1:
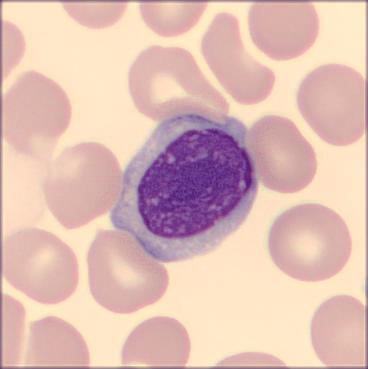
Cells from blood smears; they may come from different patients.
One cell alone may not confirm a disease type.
Lymphocyte.
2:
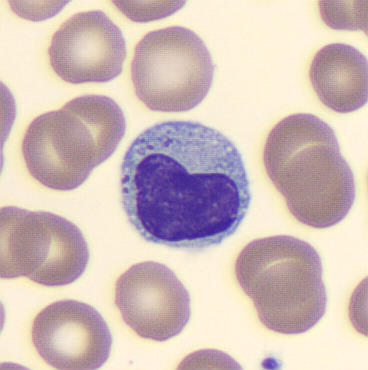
Large granular lymphocyte.
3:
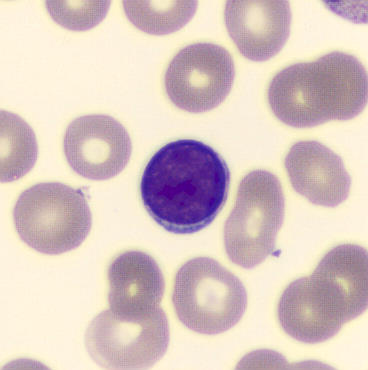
Chronic lymphocytic leukemia cell.
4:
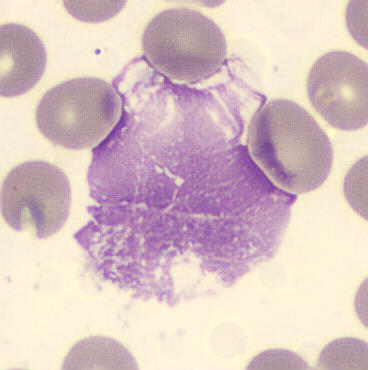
Lysed cell.
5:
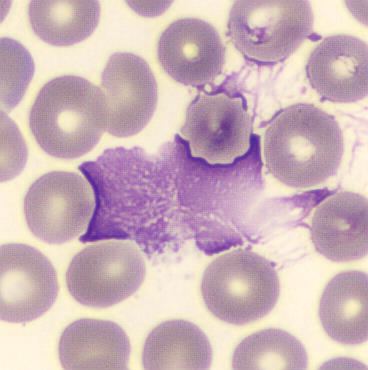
Lysed cell.
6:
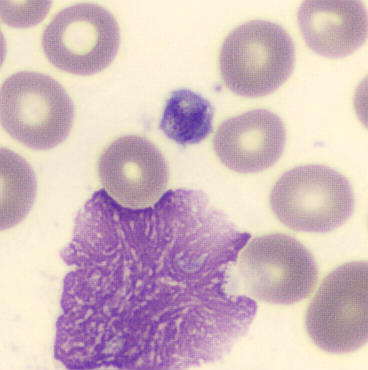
Lysed cell.
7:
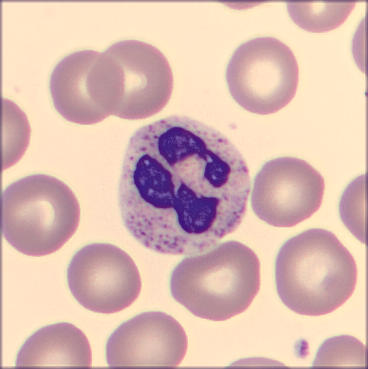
Neutrophil.
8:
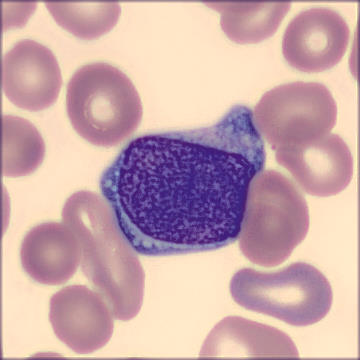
Lymphoblast.